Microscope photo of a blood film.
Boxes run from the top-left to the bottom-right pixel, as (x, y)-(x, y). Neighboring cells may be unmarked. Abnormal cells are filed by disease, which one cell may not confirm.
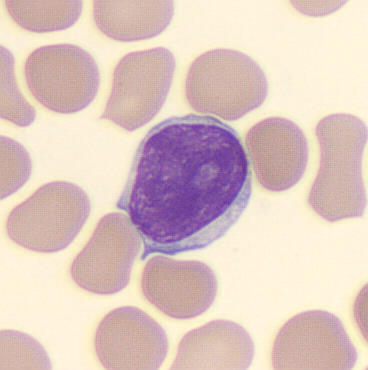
(121, 111)-(256, 259): mantle cell lymphoma cell